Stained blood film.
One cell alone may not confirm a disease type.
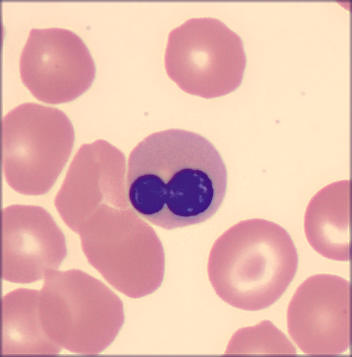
Classified as an erythroblast.